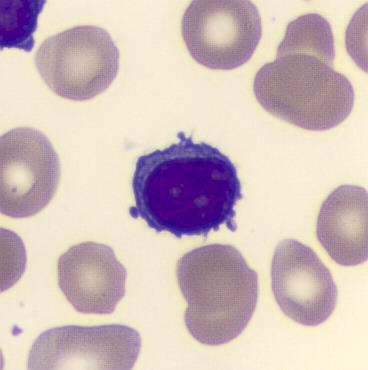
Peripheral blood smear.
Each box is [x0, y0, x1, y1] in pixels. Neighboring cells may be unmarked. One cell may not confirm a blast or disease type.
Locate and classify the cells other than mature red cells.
Lymphocyte: [129, 134, 243, 239]